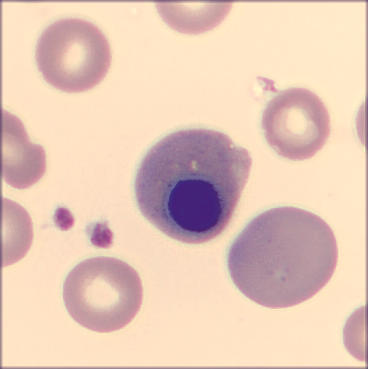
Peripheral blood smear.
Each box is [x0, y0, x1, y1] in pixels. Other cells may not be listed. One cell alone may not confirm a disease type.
Erythroblast: [133, 125, 249, 245]